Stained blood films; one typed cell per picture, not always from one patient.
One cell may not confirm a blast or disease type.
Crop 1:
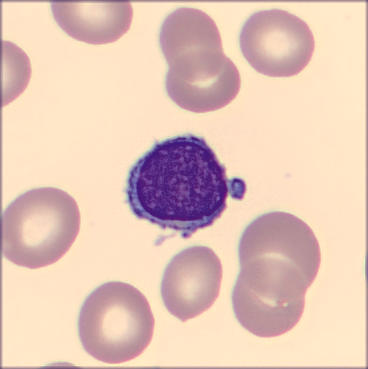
Chronic lymphocytic leukemia cell.
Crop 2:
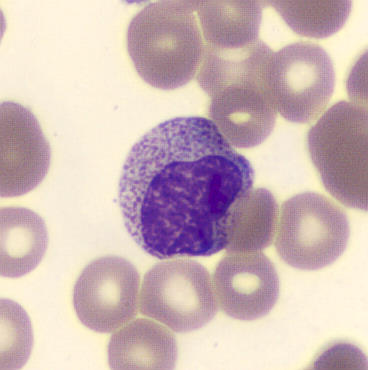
Myelocyte.